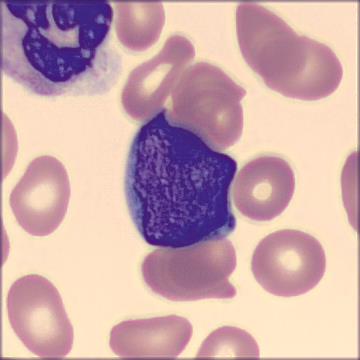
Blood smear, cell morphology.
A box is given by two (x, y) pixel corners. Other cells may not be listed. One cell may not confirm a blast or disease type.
Neutrophil: (0, 0)-(144, 104)
Undifferentiated blast: (123, 112)-(238, 249)